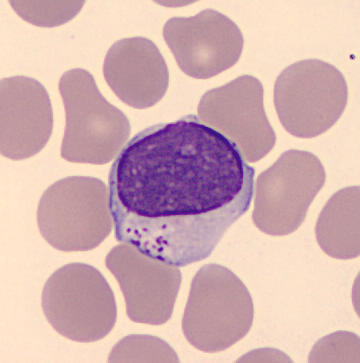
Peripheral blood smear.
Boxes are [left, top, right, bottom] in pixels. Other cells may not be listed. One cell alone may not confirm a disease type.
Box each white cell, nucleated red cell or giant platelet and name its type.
Large granular lymphocyte: [106, 115, 253, 267]